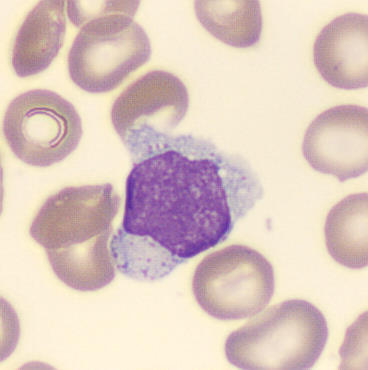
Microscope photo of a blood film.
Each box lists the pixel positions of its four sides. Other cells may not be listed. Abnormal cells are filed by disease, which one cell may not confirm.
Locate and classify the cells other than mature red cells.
Large granular lymphocyte: left=106, top=124, right=260, bottom=287